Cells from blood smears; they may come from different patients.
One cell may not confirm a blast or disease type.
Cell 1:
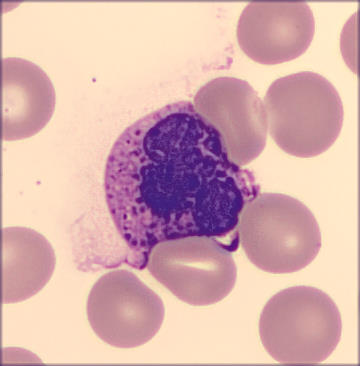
Basophil.
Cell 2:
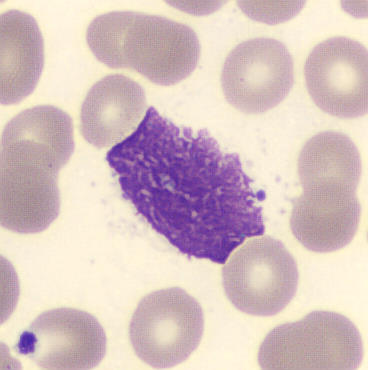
Lysed cell.
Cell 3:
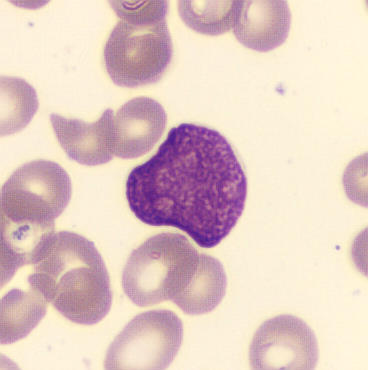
Lymphoblast.
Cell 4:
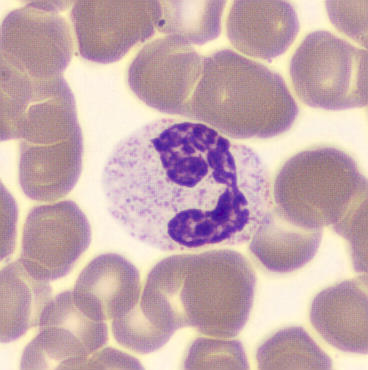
Neutrophil.